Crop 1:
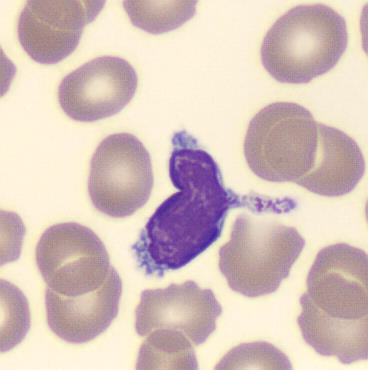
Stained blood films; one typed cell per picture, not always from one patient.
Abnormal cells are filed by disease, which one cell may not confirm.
Large granular lymphocyte.
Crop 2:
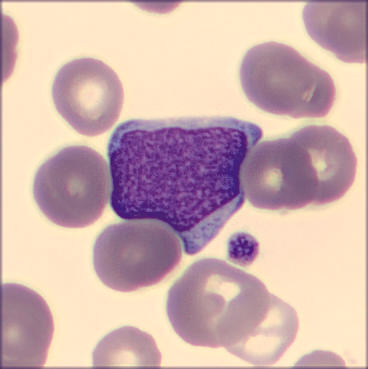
Undifferentiated blast.
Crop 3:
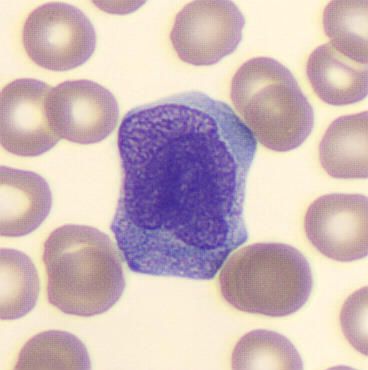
Monoblast.
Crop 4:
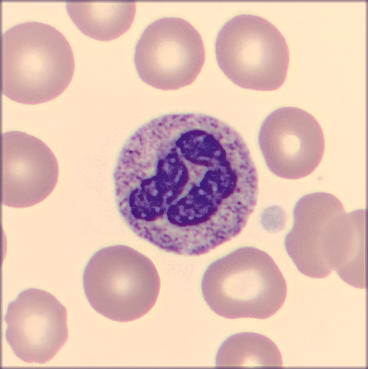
Neutrophil.
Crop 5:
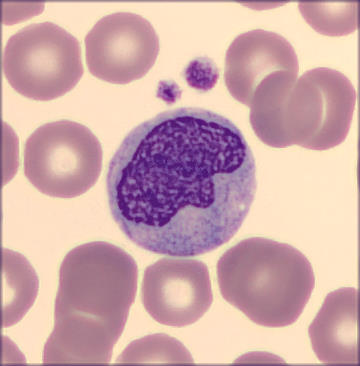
Monocyte.
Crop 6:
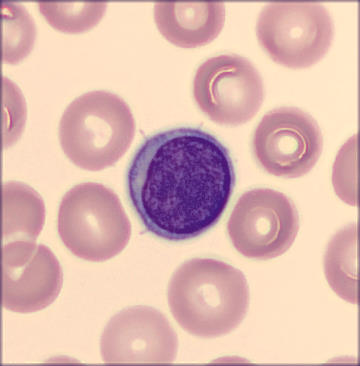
Lymphocyte.